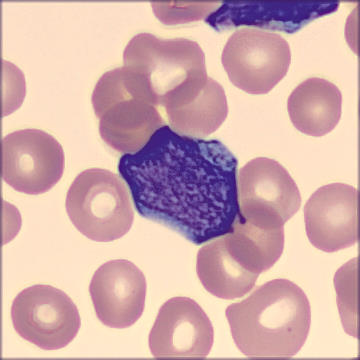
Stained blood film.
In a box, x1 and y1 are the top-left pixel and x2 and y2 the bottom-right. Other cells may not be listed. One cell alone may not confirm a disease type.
Lymphoblast: x1=119 y1=123 x2=239 y2=244